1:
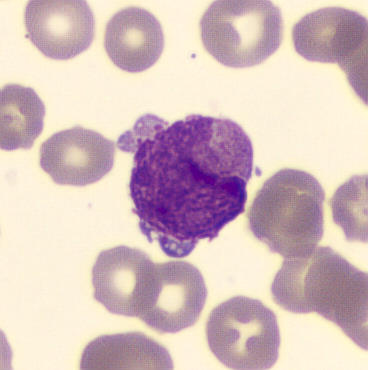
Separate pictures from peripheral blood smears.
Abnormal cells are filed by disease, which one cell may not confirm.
Acute promyelocytic leukemia (AML-M3) cell.
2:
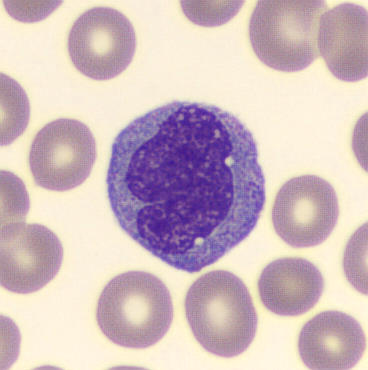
Monocyte.
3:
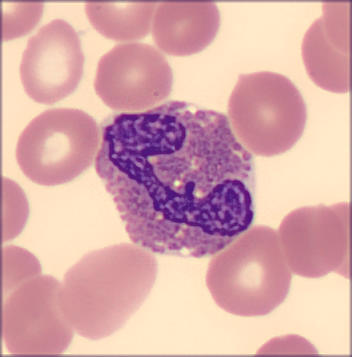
Eosinophil.
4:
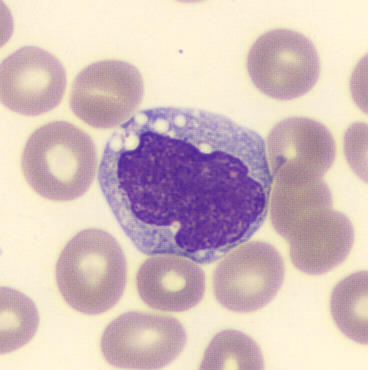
Monocyte.
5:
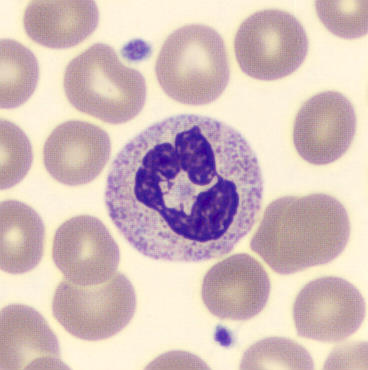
Neutrophil.
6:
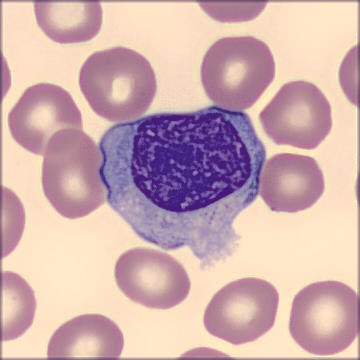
Hyperbasophilic/activated lymphocyte.